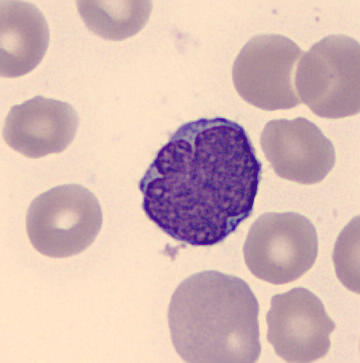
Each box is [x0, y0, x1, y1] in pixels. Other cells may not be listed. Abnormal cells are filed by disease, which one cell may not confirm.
Microscope photo of a blood film.
[138, 114, 261, 249]: mantle cell lymphoma cell